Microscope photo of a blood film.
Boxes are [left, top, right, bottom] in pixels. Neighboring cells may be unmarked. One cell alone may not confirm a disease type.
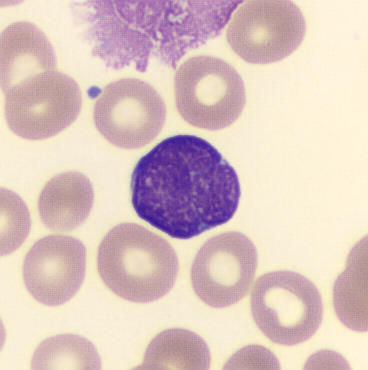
[76, 5, 253, 68]: lysed cell
[128, 133, 242, 241]: mantle cell lymphoma cell